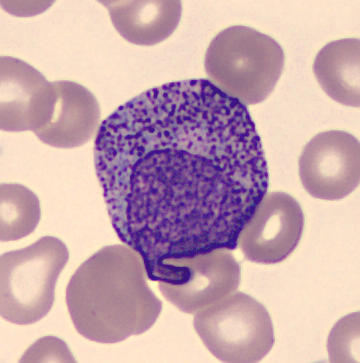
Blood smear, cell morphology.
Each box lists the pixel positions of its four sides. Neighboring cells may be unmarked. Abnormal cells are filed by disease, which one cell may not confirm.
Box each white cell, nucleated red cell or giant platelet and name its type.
Promyelocyte: left=90, top=73, right=270, bottom=279